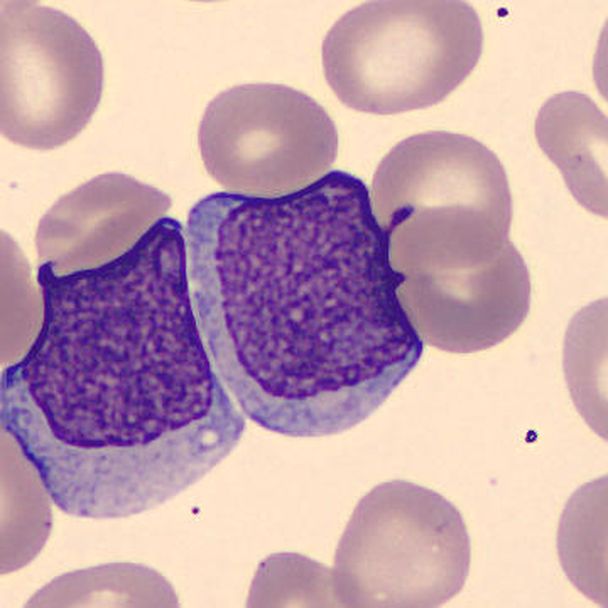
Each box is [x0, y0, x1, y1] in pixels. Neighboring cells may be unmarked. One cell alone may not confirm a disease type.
Peripheral blood smear.
[2, 195, 263, 524]: myeloblast
[186, 169, 424, 440]: myeloblast